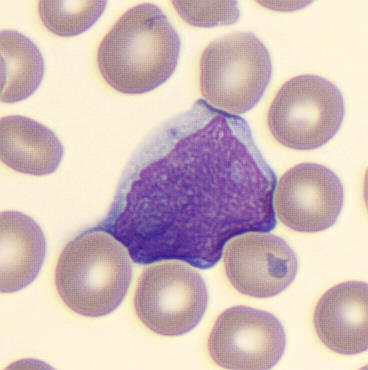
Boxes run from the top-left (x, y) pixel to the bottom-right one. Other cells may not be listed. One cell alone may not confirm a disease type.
Peripheral blood smear.
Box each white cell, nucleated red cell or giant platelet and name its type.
Myeloblast: (99, 100) to (281, 272)